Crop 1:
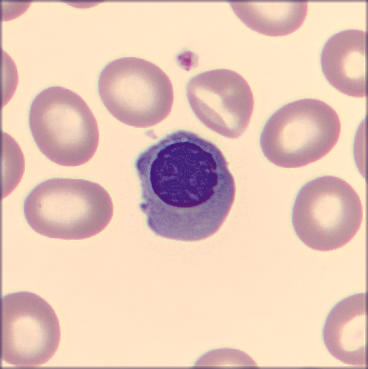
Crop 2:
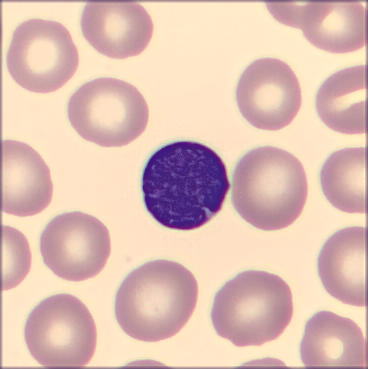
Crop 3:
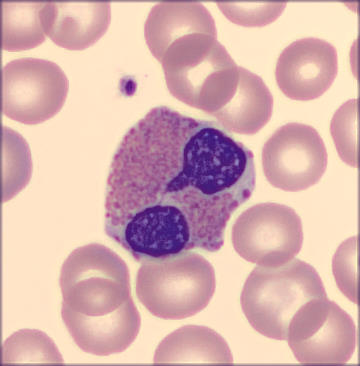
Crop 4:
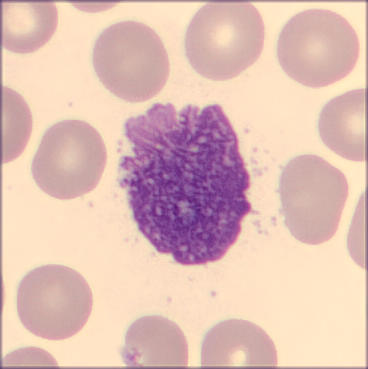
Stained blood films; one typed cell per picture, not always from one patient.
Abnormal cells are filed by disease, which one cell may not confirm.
Crop 1: erythroblast
Crop 2: follicular lymphoma cell
Crop 3: eosinophil
Crop 4: lysed cell